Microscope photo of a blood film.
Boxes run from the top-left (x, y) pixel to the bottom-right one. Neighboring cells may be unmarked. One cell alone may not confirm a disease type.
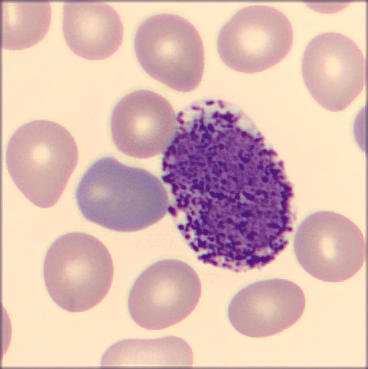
Basophil: (159, 100) to (296, 274)